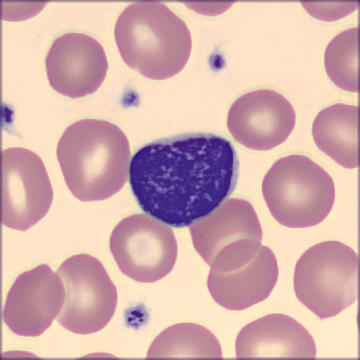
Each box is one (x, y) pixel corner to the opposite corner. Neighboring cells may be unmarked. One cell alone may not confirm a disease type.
Peripheral blood smear.
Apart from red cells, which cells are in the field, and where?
Chronic lymphocytic leukemia cell: (128, 129) to (239, 227)